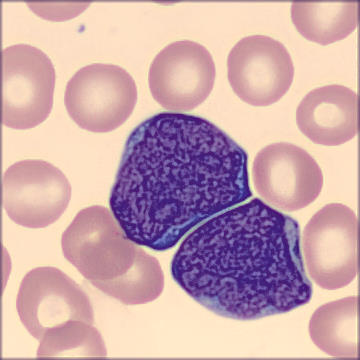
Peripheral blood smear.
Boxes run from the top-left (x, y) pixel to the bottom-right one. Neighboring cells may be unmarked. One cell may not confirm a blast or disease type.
(107, 111) to (250, 252): undifferentiated blast
(168, 199) to (320, 320): undifferentiated blast